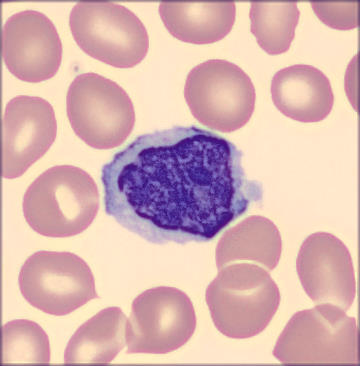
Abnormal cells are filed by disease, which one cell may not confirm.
Blood smear, cell morphology.
Chronic lymphocytic leukemia cell.